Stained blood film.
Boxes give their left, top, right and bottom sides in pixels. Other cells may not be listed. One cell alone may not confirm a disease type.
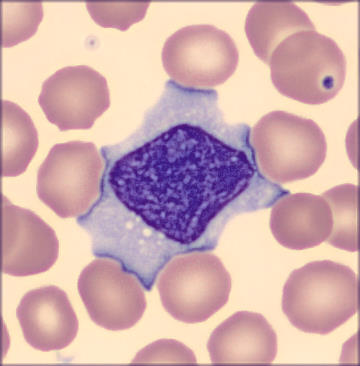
Marginal zone lymphoma cell: left=80, top=82, right=272, bottom=290